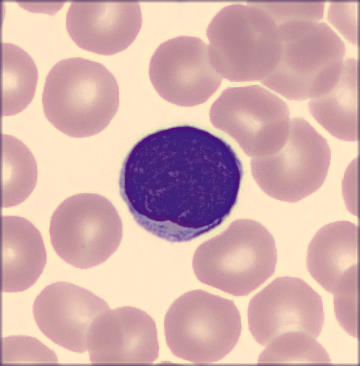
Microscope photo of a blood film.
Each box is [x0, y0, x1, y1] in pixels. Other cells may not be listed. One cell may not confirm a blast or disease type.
Lymphocyte: [118, 123, 243, 244]